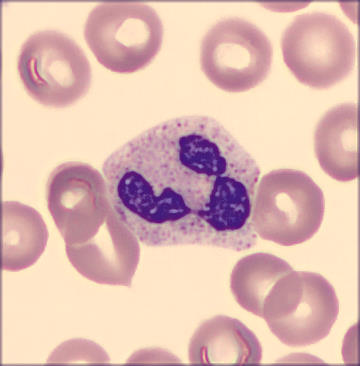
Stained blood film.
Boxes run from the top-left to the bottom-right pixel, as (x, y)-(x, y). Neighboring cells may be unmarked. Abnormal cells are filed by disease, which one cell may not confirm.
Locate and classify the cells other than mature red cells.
Neutrophil: (101, 113)-(262, 255)